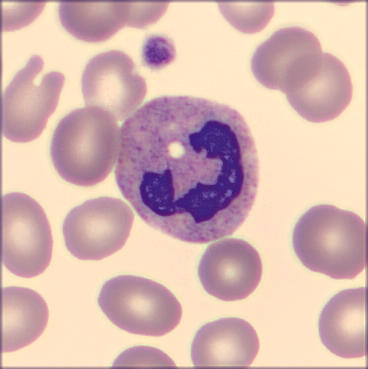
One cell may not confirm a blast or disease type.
Peripheral blood smear.
Neutrophil.